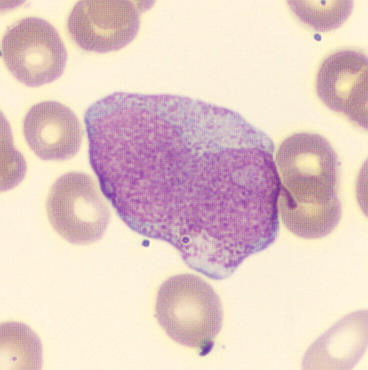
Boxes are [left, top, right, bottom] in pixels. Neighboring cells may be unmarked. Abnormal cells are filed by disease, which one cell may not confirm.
Blood smear, cell morphology.
Acute promyelocytic leukemia (AML-M3) cell: [87, 88, 280, 284]